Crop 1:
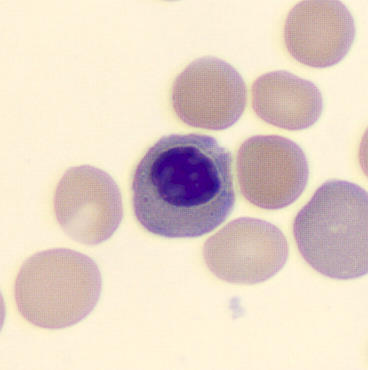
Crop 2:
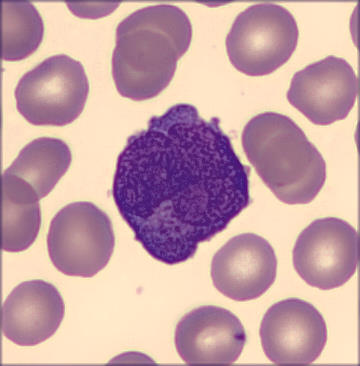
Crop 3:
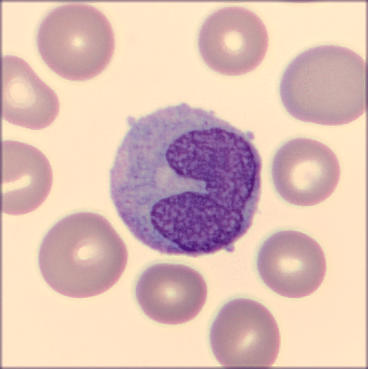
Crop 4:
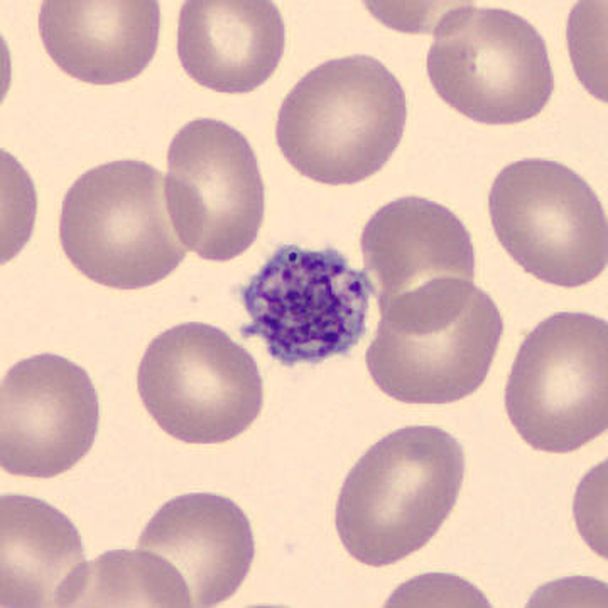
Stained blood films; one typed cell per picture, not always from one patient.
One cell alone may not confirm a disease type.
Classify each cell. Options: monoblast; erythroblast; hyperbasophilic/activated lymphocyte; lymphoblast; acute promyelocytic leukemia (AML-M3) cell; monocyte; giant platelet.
Crop 1: erythroblast
Crop 2: acute promyelocytic leukemia (AML-M3) cell
Crop 3: monocyte
Crop 4: giant platelet